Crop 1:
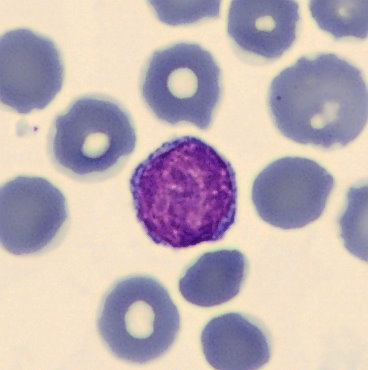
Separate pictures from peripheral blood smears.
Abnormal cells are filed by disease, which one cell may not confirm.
Chronic lymphocytic leukemia cell.
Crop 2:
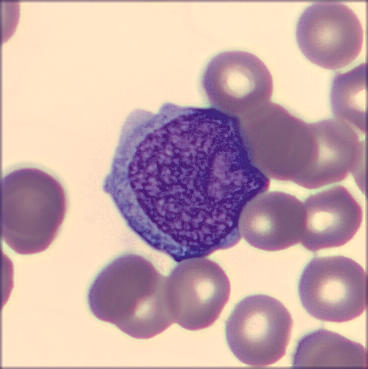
Lymphoblast.